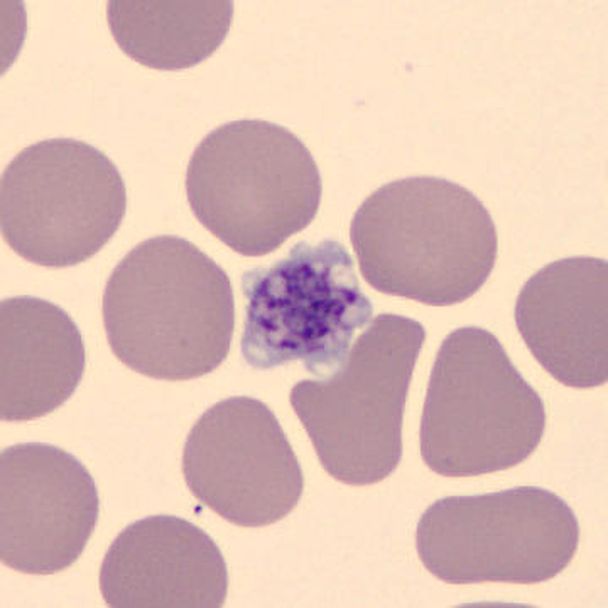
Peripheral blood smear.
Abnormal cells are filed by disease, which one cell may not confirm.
The cell is a giant platelet.